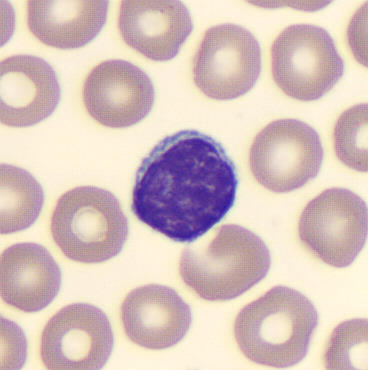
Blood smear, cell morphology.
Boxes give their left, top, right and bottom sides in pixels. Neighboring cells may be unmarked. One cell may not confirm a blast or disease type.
left=130, top=126, right=241, bottom=242: chronic lymphocytic leukemia cell